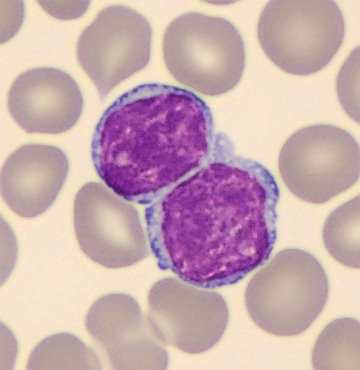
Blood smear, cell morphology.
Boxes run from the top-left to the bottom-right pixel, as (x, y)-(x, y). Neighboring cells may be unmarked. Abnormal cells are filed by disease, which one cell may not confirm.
Chronic lymphocytic leukemia cell: (90, 80)-(215, 201)
Chronic lymphocytic leukemia cell: (147, 135)-(281, 290)